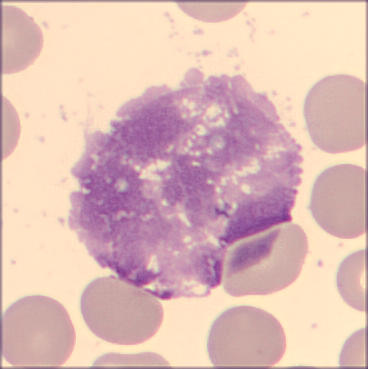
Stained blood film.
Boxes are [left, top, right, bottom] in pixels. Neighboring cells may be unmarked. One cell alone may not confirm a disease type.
[73, 66, 301, 300]: lysed cell